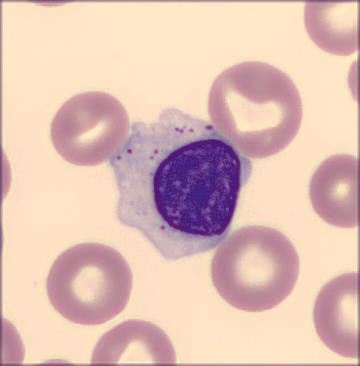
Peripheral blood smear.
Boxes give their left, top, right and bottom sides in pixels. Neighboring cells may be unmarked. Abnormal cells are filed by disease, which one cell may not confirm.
Large granular lymphocyte: left=109, top=108, right=246, bottom=261